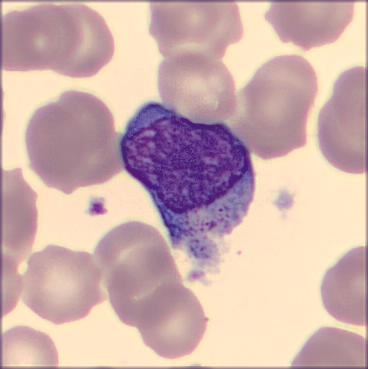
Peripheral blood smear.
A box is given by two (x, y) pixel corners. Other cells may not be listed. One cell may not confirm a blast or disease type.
Hyperbasophilic/activated lymphocyte: (120, 101)-(256, 270)